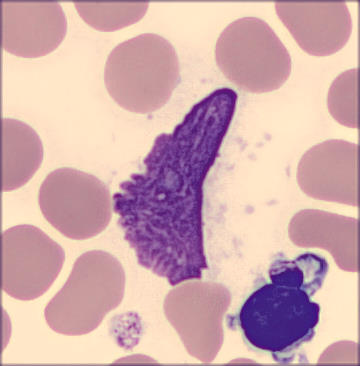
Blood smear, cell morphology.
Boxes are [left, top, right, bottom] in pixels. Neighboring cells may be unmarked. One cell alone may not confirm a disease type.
Lysed cell: [113, 96, 236, 288]